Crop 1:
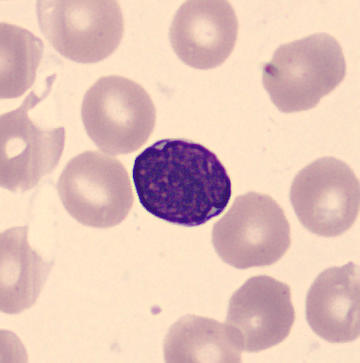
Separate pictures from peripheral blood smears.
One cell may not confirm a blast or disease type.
Follicular lymphoma cell.
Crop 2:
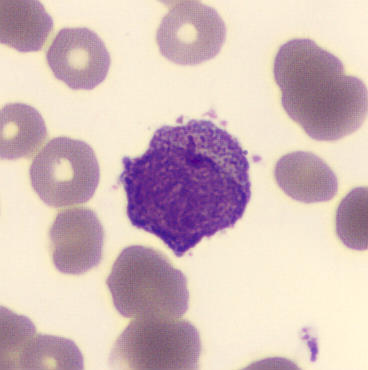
Acute promyelocytic leukemia (AML-M3) cell.
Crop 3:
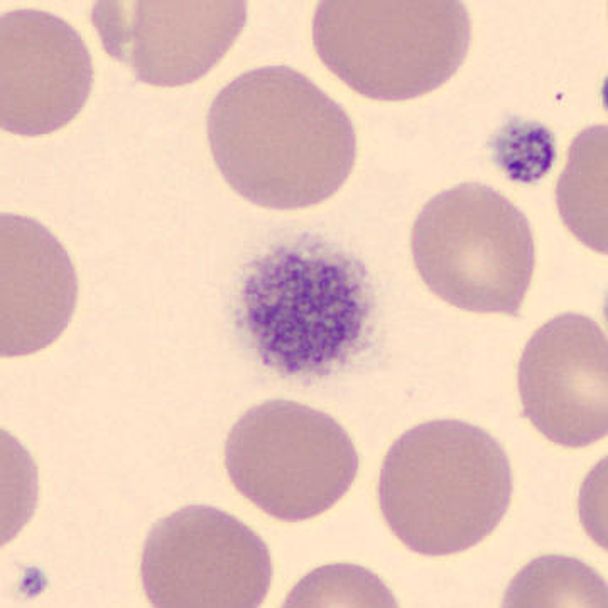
Giant platelet.